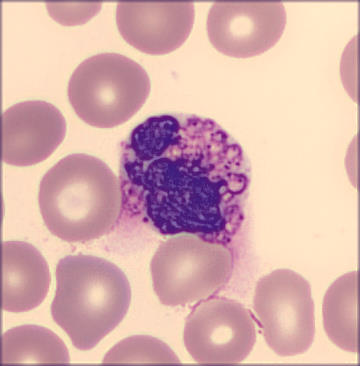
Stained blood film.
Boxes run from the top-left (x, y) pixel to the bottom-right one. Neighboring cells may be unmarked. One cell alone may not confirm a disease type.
Basophil: (116, 109) to (255, 277)